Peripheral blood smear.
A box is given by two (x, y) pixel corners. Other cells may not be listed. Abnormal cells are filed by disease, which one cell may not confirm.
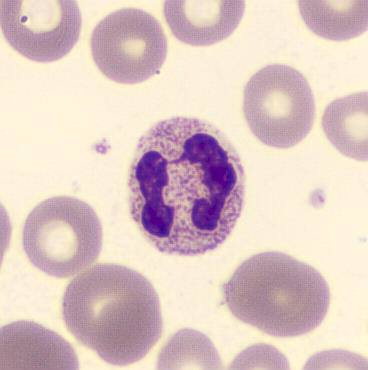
(126, 114)-(249, 260): neutrophil